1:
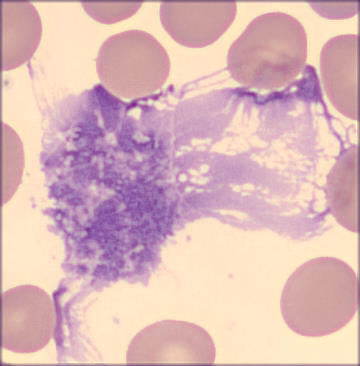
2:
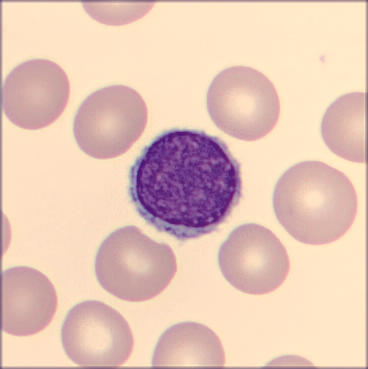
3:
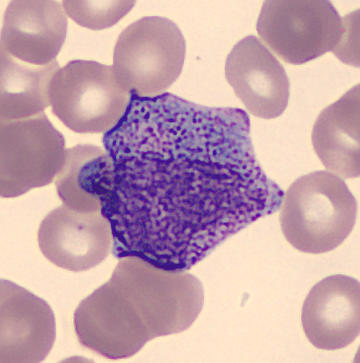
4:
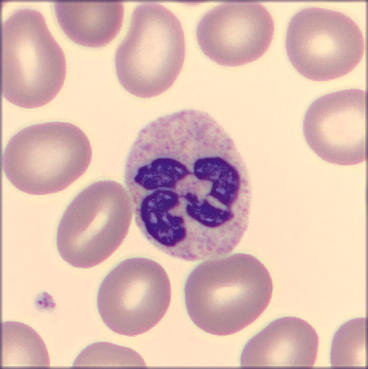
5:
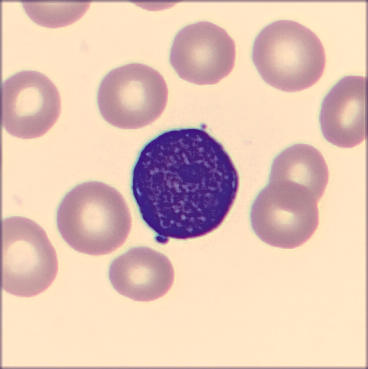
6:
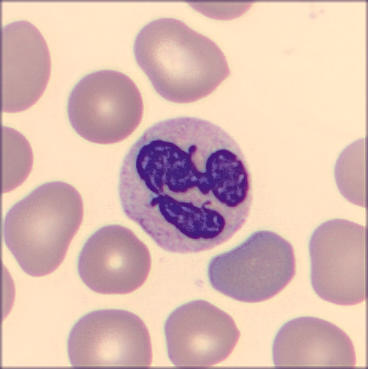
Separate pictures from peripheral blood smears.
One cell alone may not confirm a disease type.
1: lysed cell
2: marginal zone lymphoma cell
3: myelocyte
4: neutrophil
5: lymphoblast
6: neutrophil